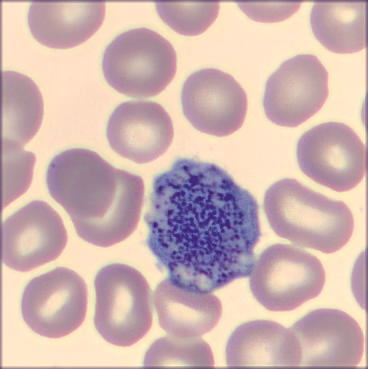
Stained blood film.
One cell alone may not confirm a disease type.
Cell type: giant platelet.